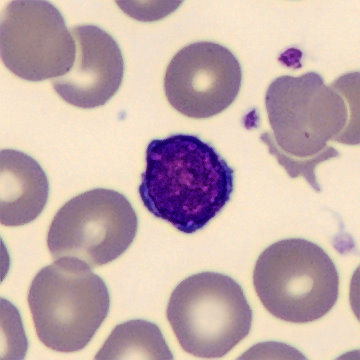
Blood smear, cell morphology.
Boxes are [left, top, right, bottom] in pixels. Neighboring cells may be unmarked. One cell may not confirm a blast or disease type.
Lymphocyte: [138, 130, 236, 235]